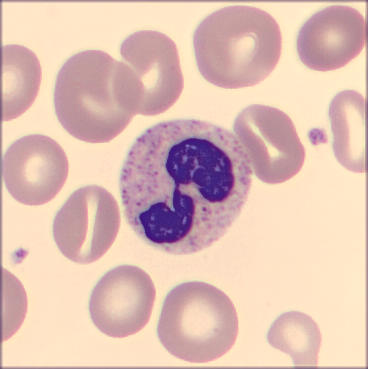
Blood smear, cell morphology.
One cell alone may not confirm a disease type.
Neutrophil.